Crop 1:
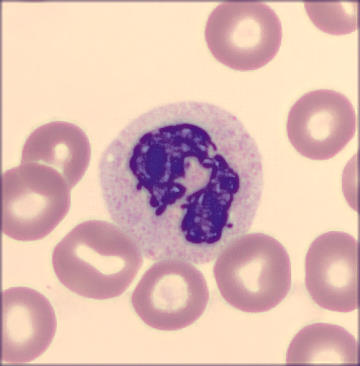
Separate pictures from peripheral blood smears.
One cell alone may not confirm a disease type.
Neutrophil.
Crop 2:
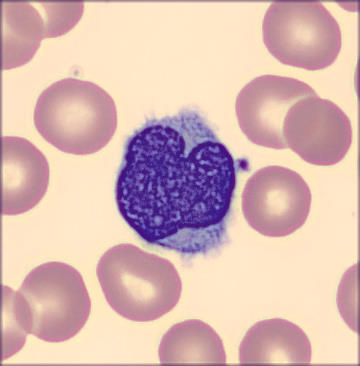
Marginal zone lymphoma cell.
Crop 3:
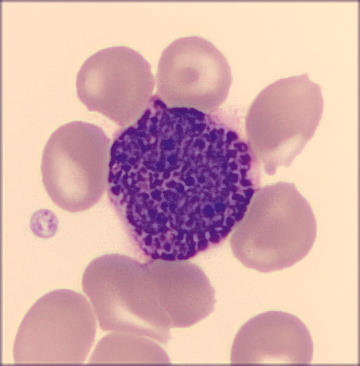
Basophil.